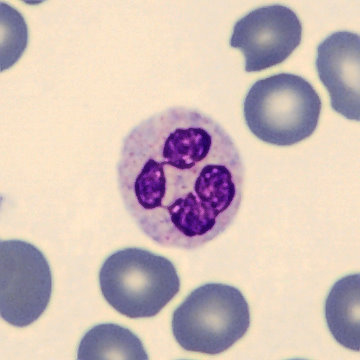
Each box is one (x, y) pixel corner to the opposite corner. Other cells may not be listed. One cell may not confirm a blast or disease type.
Microscope photo of a blood film.
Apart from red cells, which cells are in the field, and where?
Neutrophil: (115, 103) to (246, 251)